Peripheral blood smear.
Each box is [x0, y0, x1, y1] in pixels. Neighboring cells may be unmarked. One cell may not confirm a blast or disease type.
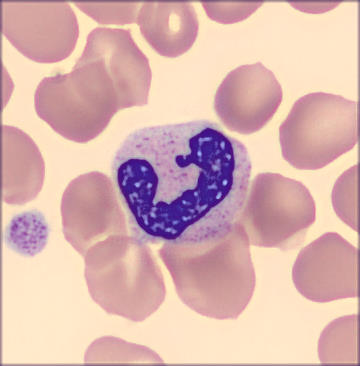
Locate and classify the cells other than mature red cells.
Neutrophil: [111, 118, 251, 245]